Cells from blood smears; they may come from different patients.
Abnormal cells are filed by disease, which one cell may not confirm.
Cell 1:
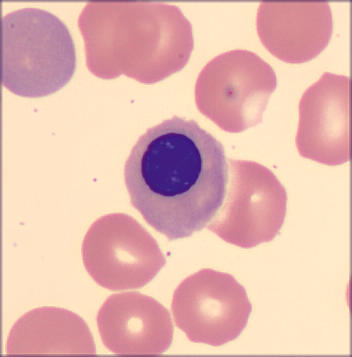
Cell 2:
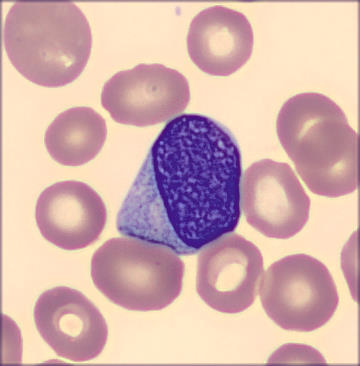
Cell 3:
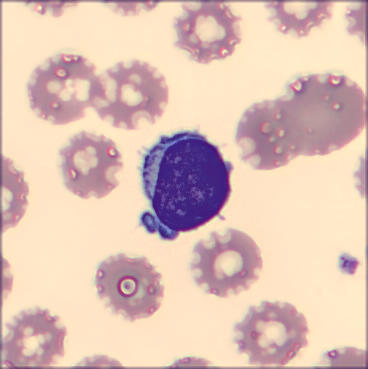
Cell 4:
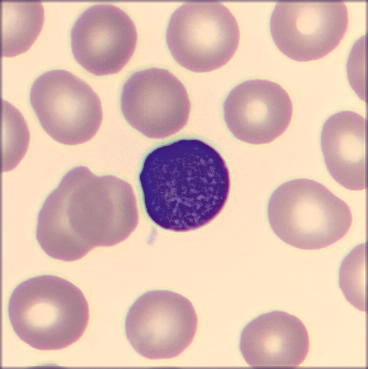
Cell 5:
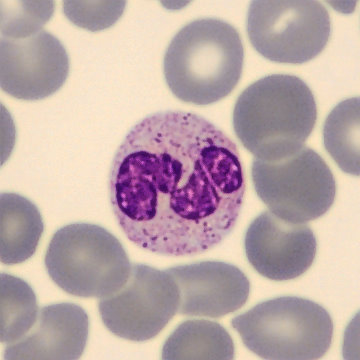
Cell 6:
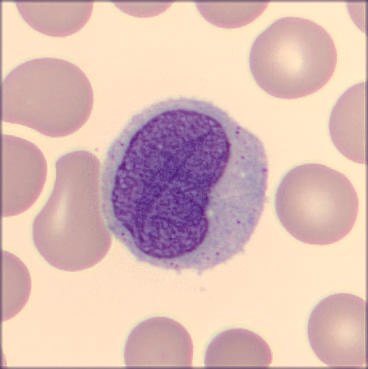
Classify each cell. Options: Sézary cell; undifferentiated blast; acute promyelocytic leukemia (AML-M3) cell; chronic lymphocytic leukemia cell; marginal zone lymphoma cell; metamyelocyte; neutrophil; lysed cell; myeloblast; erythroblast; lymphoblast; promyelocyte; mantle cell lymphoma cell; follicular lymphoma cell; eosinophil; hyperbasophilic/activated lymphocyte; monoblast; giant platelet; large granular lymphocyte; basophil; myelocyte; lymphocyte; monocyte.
Cell 1: erythroblast
Cell 2: undifferentiated blast
Cell 3: lymphocyte
Cell 4: follicular lymphoma cell
Cell 5: neutrophil
Cell 6: monocyte